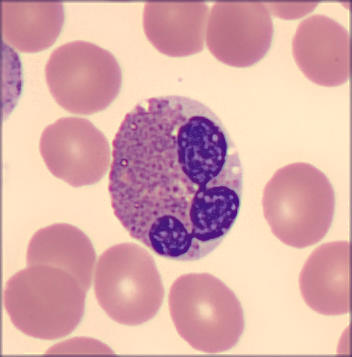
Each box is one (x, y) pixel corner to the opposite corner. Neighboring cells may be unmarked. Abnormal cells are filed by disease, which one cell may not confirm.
Blood smear, cell morphology.
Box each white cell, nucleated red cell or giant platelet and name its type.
Eosinophil: (106, 94) to (244, 262)